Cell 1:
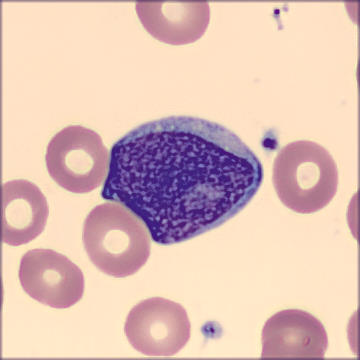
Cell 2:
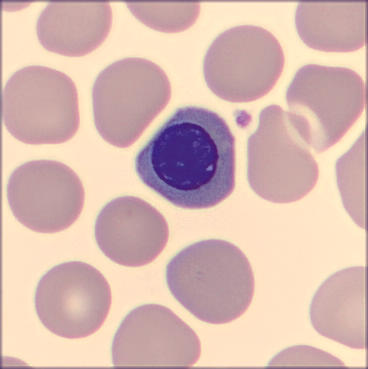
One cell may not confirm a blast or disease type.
Cells from blood smears; they may come from different patients.
Cell 1: undifferentiated blast
Cell 2: erythroblast